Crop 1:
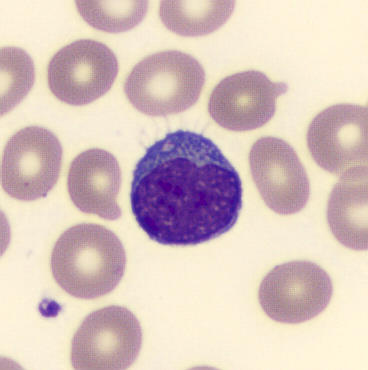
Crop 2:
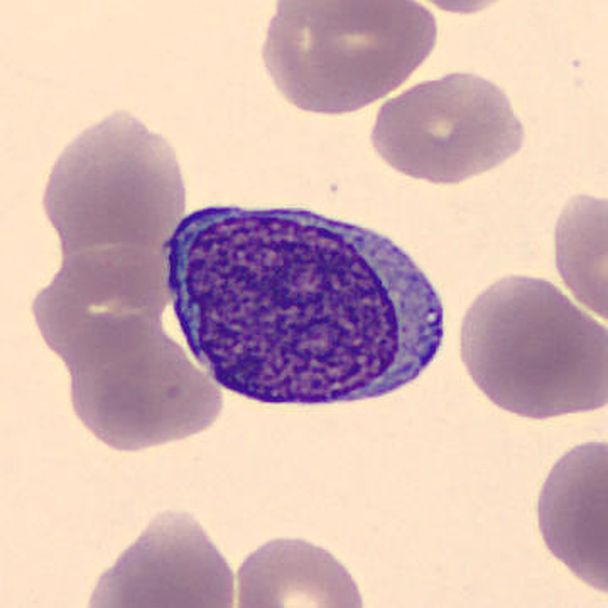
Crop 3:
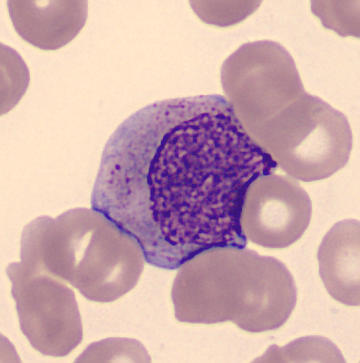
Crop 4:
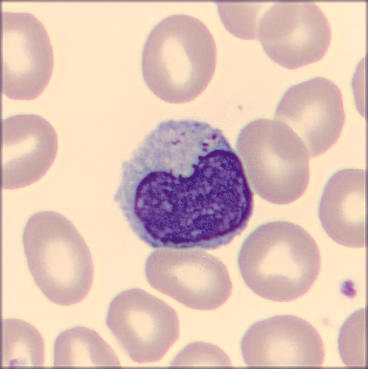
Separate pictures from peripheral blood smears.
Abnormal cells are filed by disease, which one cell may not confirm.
Crop 1: hyperbasophilic/activated lymphocyte
Crop 2: myeloblast
Crop 3: large granular lymphocyte
Crop 4: large granular lymphocyte